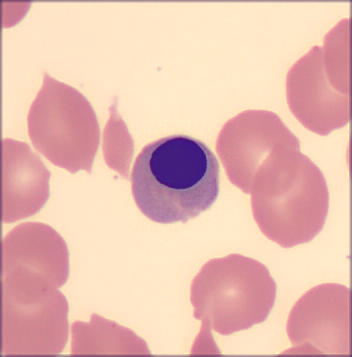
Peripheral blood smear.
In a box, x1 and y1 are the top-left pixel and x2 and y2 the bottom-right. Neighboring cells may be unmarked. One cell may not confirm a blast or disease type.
Erythroblast: x1=130 y1=132 x2=220 y2=224